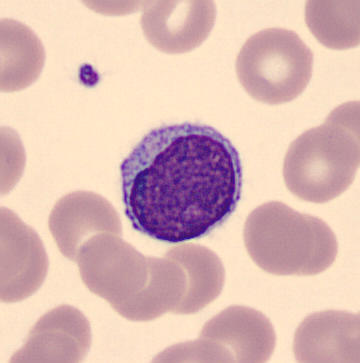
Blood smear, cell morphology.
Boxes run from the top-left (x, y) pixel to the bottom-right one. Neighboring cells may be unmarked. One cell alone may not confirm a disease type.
Marginal zone lymphoma cell: (118, 120) to (244, 244)